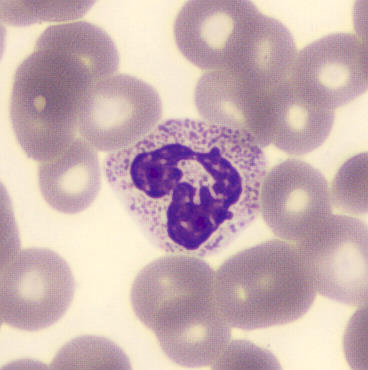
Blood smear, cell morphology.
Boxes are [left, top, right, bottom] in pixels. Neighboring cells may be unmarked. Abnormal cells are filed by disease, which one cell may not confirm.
Neutrophil: [103, 115, 268, 261]